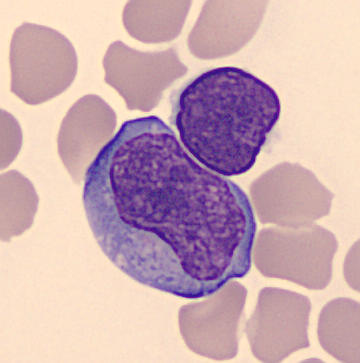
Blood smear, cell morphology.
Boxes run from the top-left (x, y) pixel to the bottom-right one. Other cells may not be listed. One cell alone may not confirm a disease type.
(81, 115) to (255, 300): hyperbasophilic/activated lymphocyte
(174, 69) to (276, 154): lymphocyte